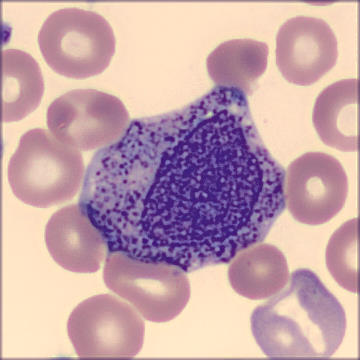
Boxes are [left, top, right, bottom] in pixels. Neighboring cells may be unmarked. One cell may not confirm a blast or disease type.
Blood smear, cell morphology.
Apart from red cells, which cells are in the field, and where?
Promyelocyte: [82, 84, 284, 275]